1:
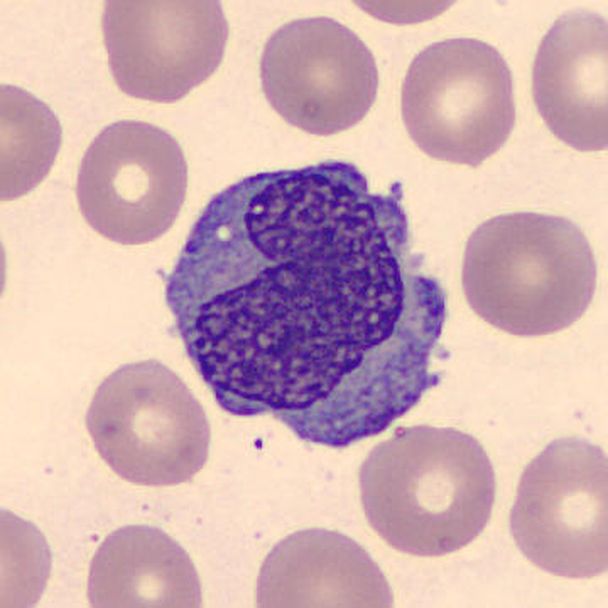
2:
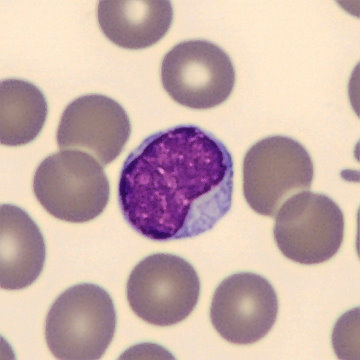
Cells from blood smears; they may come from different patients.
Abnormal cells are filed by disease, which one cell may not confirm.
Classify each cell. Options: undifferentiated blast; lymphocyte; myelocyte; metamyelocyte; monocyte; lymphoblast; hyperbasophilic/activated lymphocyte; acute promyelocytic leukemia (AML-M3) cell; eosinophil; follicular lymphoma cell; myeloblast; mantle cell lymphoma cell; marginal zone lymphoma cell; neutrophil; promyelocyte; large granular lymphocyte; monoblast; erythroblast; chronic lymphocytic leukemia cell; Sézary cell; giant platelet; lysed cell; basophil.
1: monocyte
2: follicular lymphoma cell